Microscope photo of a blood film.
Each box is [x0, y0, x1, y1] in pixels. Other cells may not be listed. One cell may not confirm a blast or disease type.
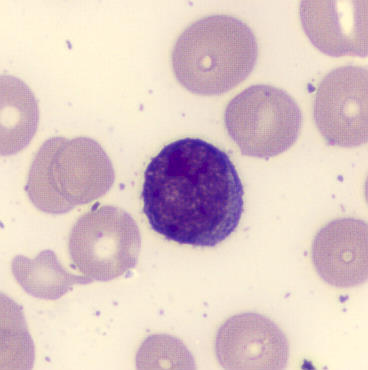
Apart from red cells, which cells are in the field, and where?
Lymphoblast: [139, 134, 246, 250]